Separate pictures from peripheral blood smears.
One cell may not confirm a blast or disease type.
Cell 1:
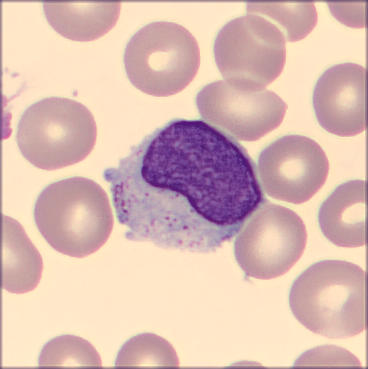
Chronic lymphocytic leukemia cell.
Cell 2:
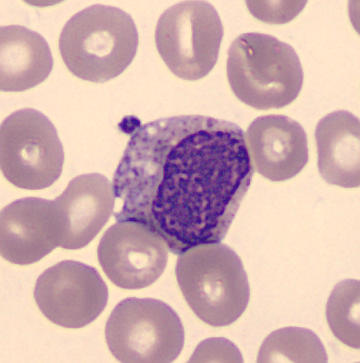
Myelocyte.
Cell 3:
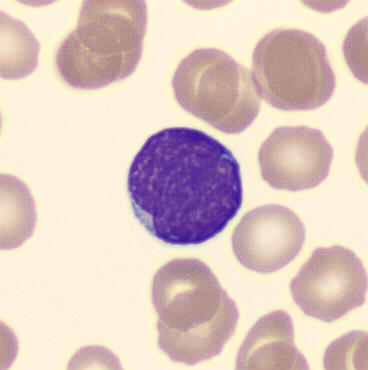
Mantle cell lymphoma cell.